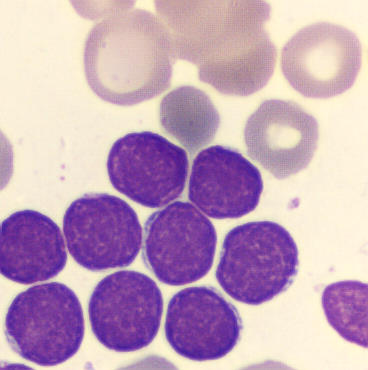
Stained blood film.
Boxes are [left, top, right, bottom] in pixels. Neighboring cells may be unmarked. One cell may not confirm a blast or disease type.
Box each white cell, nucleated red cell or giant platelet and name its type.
9 cells are marked: follicular lymphoma cell (9).
Follicular lymphoma cell: [0, 209, 67, 284]
Follicular lymphoma cell: [11, 292, 79, 359]
Follicular lymphoma cell: [60, 192, 141, 271]
Follicular lymphoma cell: [86, 277, 151, 347]
Follicular lymphoma cell: [103, 129, 190, 207]
Follicular lymphoma cell: [163, 200, 202, 282]
Follicular lymphoma cell: [171, 301, 232, 340]
Follicular lymphoma cell: [186, 144, 264, 220]
Follicular lymphoma cell: [209, 209, 301, 301]